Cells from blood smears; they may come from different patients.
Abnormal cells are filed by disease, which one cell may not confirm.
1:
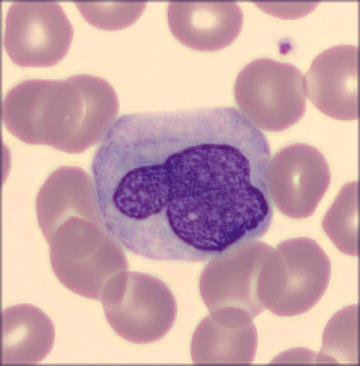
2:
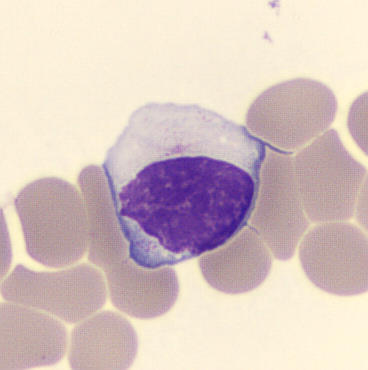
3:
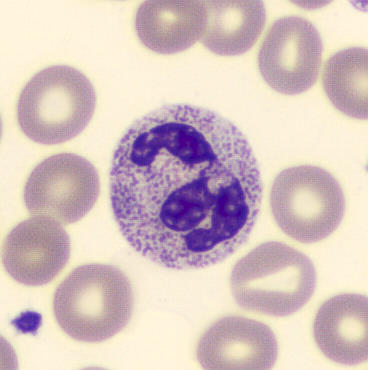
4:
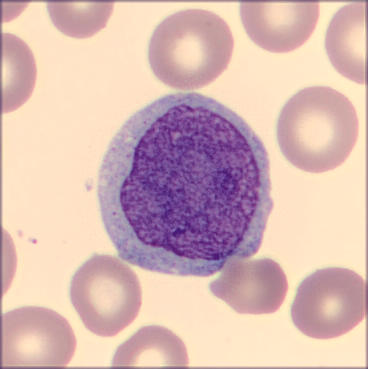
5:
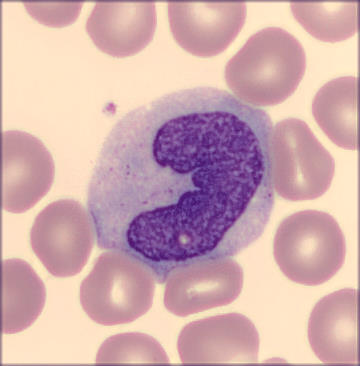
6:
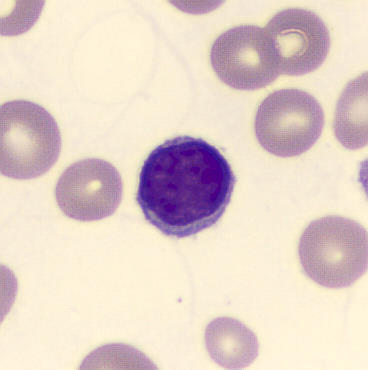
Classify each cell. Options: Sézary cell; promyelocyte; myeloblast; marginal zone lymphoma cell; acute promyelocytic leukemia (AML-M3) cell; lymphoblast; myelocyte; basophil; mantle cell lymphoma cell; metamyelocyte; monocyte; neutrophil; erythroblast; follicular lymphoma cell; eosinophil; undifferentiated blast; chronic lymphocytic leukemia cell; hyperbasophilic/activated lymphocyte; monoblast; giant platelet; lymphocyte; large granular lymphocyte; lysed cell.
1: monocyte
2: hyperbasophilic/activated lymphocyte
3: neutrophil
4: monoblast
5: monocyte
6: lymphocyte